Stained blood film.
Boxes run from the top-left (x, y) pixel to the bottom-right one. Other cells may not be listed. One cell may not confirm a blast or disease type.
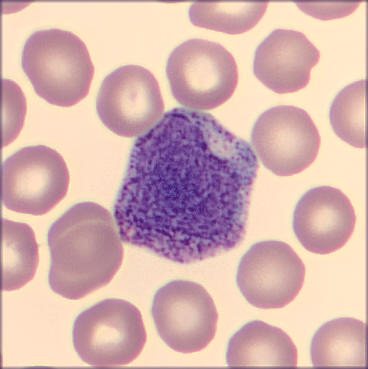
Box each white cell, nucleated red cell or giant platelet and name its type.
Promyelocyte: (112, 108) to (258, 265)